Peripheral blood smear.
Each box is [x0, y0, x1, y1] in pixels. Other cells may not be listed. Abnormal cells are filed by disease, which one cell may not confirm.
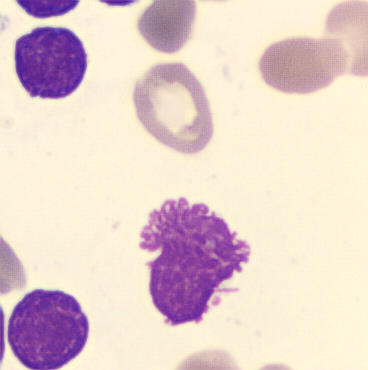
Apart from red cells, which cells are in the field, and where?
Follicular lymphoma cell: [5, 285, 93, 369]
Follicular lymphoma cell: [11, 25, 88, 100]
Lysed cell: [127, 184, 318, 370]
3 cells are marked: follicular lymphoma cell (2) and lysed cell (1).